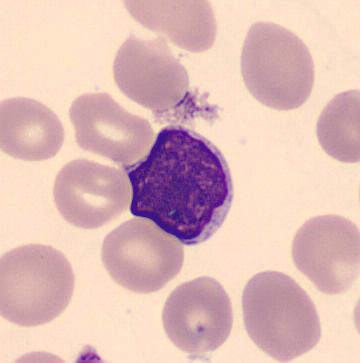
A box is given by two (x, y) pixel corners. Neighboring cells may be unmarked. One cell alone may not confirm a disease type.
Blood smear, cell morphology.
(125, 126)-(234, 246): chronic lymphocytic leukemia cell